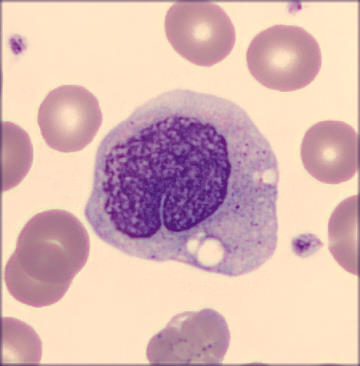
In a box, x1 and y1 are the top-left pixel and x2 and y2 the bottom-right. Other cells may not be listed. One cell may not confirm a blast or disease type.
Microscope photo of a blood film.
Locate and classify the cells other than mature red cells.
Monocyte: x1=85 y1=87 x2=276 y2=277